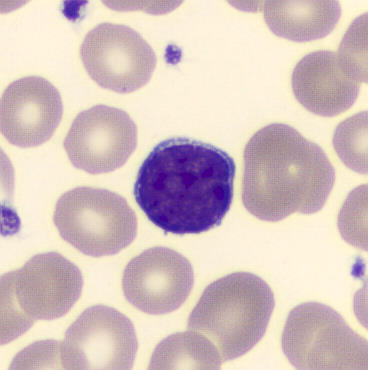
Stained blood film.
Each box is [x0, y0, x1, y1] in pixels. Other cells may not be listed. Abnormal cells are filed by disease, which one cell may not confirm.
[132, 133, 237, 236]: chronic lymphocytic leukemia cell